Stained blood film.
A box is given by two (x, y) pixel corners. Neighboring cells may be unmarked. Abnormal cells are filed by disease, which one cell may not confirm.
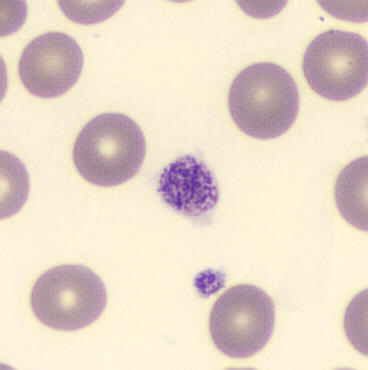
Giant platelet: (146, 145)-(231, 227)